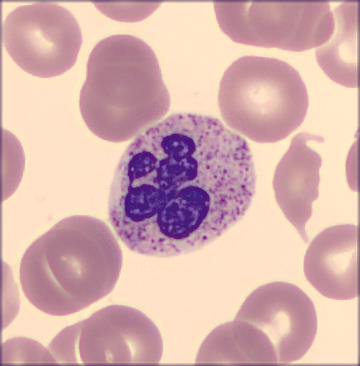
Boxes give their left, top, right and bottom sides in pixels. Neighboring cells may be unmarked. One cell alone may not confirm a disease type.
Peripheral blood smear.
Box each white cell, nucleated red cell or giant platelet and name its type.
Neutrophil: left=107, top=111, right=256, bottom=260